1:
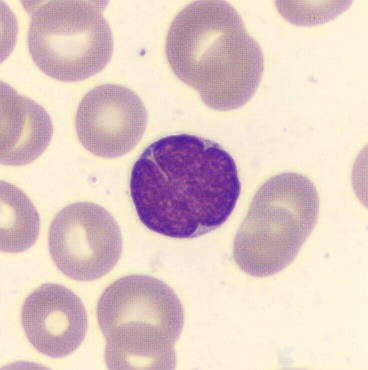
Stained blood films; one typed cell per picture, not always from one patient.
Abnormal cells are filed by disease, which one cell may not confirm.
Mantle cell lymphoma cell.
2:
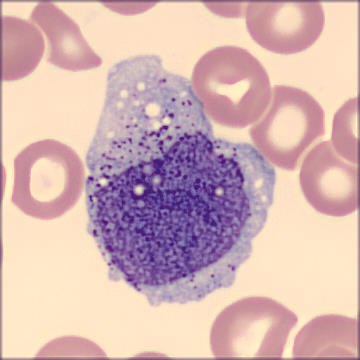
Monoblast.
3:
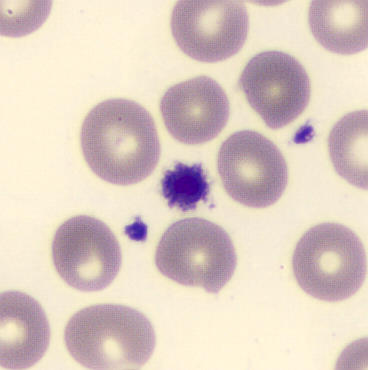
Giant platelet.
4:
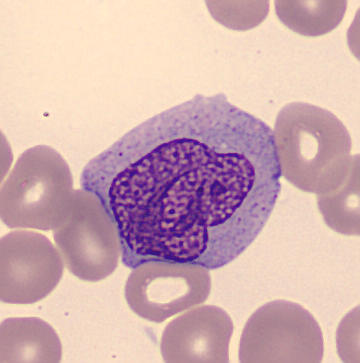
Monoblast.